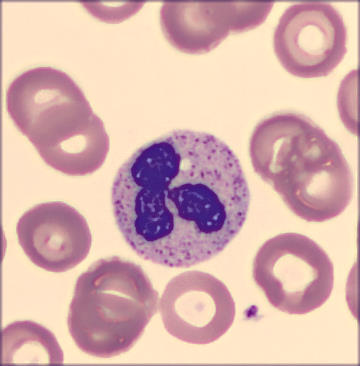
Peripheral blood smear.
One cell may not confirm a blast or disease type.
Classified as a neutrophil.